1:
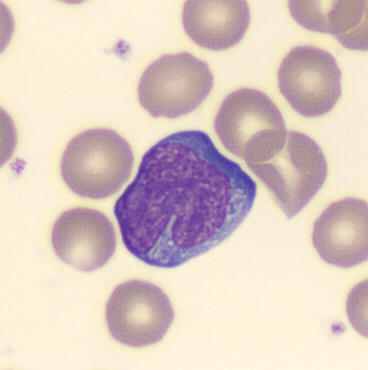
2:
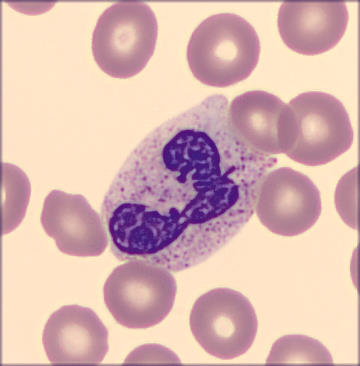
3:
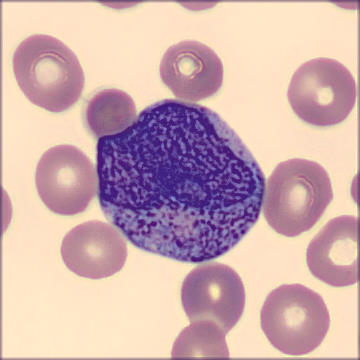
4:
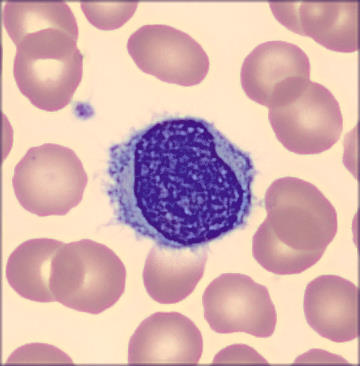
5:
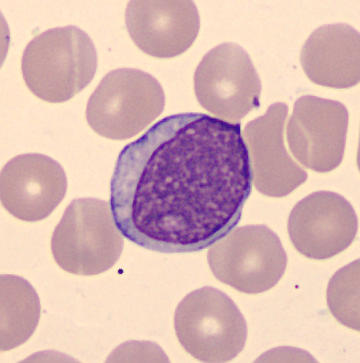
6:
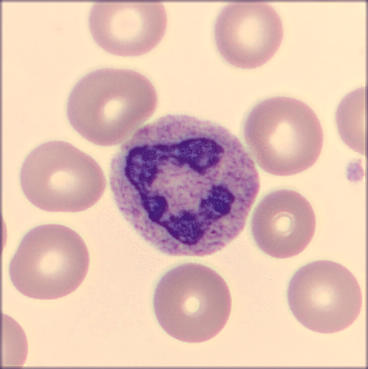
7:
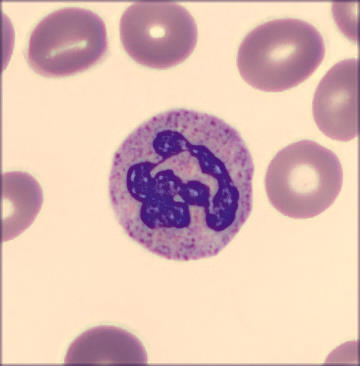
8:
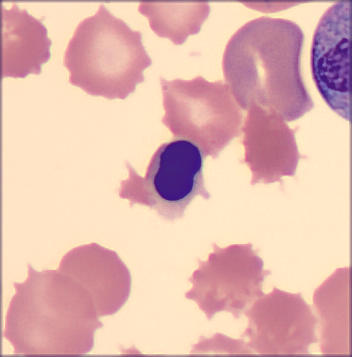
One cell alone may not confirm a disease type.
Separate pictures from peripheral blood smears.
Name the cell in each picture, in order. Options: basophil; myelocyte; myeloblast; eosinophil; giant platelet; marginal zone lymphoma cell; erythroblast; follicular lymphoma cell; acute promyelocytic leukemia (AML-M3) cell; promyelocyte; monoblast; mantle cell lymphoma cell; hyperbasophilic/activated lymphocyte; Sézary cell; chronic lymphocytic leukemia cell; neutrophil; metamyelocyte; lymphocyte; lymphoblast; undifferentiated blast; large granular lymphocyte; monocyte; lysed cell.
1: hyperbasophilic/activated lymphocyte
2: neutrophil
3: acute promyelocytic leukemia (AML-M3) cell
4: marginal zone lymphoma cell
5: mantle cell lymphoma cell
6: neutrophil
7: neutrophil
8: erythroblast